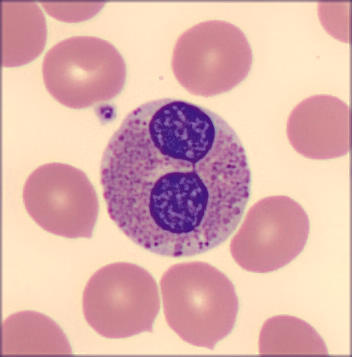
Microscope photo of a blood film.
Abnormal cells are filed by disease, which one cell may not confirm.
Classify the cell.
Eosinophil.